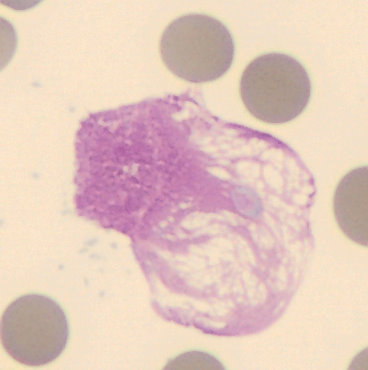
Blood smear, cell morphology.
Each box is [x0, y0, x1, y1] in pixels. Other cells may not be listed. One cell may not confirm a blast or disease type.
Lysed cell: [75, 86, 318, 340]